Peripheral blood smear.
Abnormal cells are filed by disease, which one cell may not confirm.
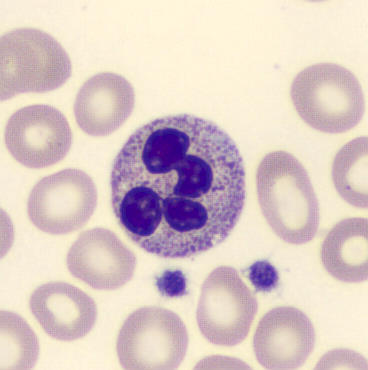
Classified as a neutrophil.